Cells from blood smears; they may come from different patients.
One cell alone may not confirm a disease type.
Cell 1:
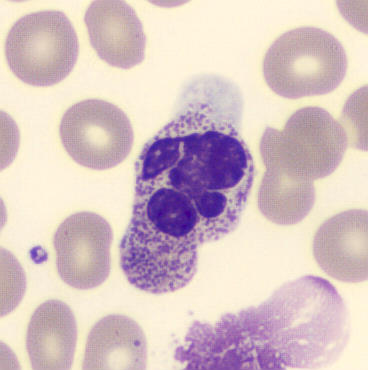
Neutrophil.
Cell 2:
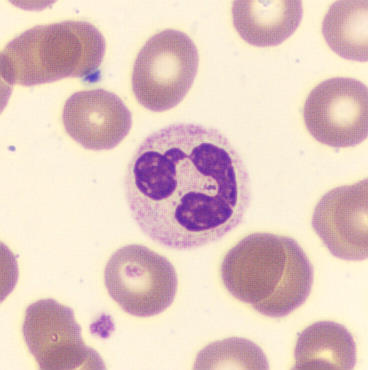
Neutrophil.